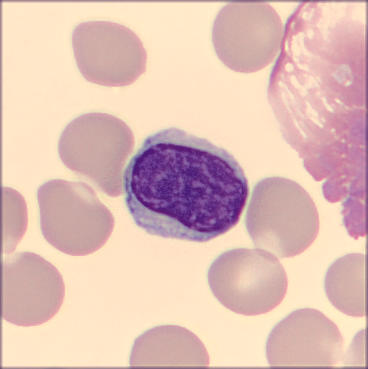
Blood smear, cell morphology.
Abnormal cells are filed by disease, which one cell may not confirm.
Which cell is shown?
Chronic lymphocytic leukemia cell.